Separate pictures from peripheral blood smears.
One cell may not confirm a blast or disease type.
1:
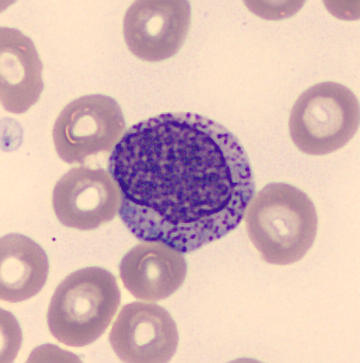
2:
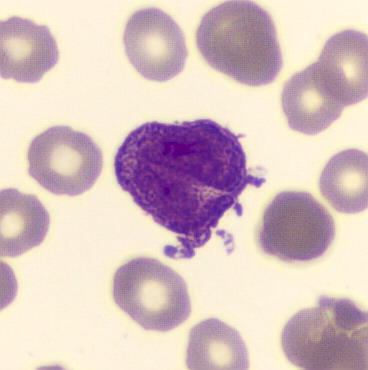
1: myelocyte
2: acute promyelocytic leukemia (AML-M3) cell